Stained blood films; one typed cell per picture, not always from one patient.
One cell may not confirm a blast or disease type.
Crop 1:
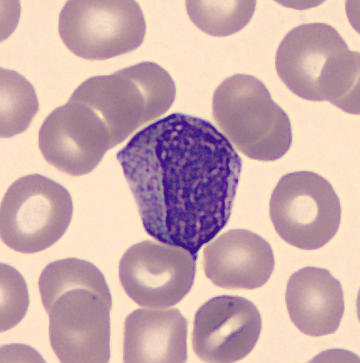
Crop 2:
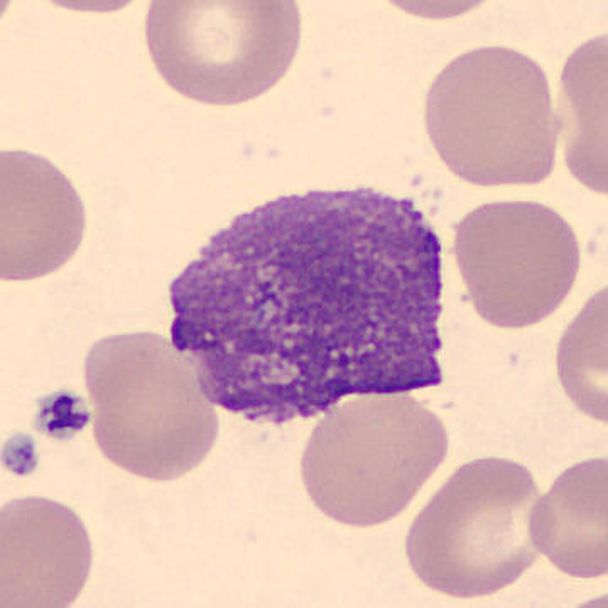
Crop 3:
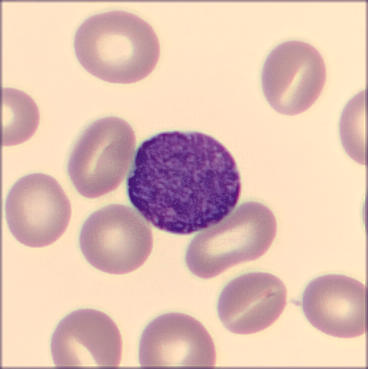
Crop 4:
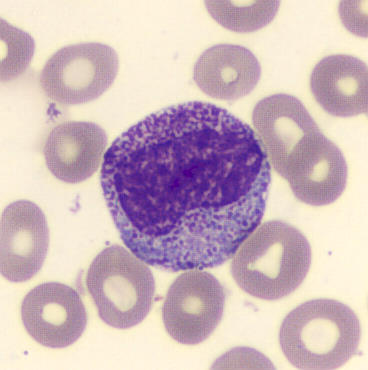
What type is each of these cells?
Crop 1: myelocyte
Crop 2: lysed cell
Crop 3: lymphoblast
Crop 4: metamyelocyte